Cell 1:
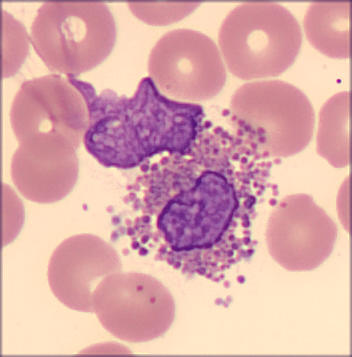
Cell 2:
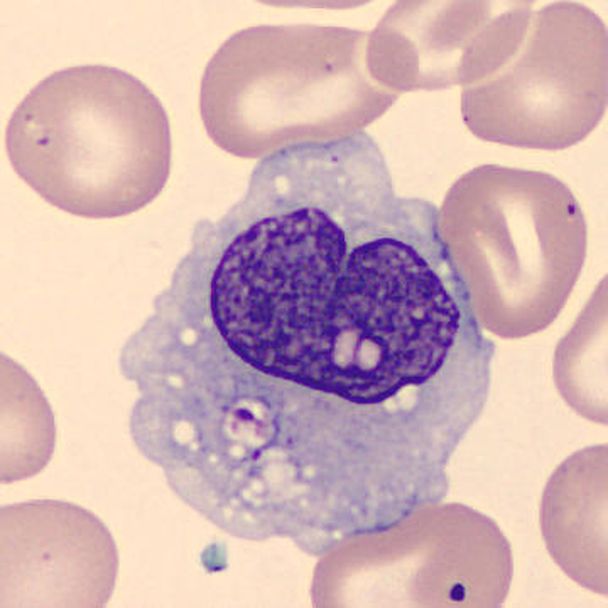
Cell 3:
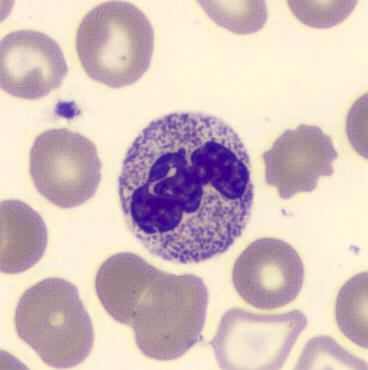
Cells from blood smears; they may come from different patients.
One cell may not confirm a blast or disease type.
Cell 1: eosinophil
Cell 2: monocyte
Cell 3: neutrophil